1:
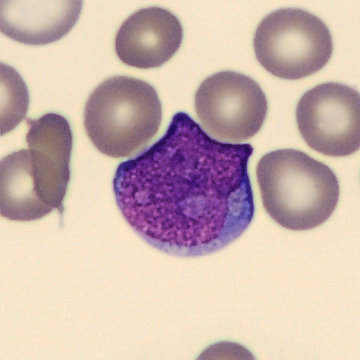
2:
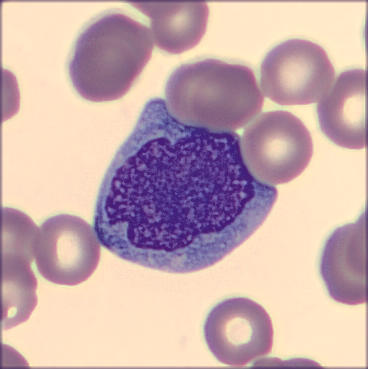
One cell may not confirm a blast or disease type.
Stained blood films; one typed cell per picture, not always from one patient.
1: undifferentiated blast
2: lymphoblast